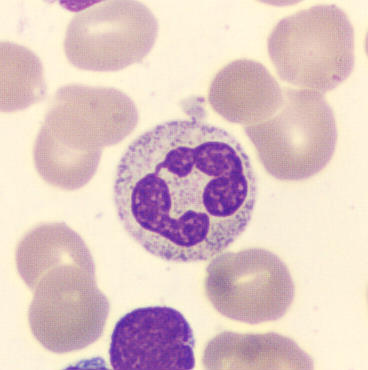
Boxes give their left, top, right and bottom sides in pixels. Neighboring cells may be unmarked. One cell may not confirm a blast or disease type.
Stained blood film.
Neutrophil: left=111, top=117, right=258, bottom=266